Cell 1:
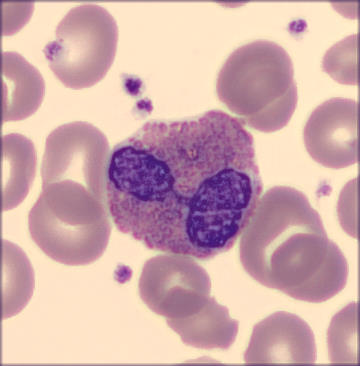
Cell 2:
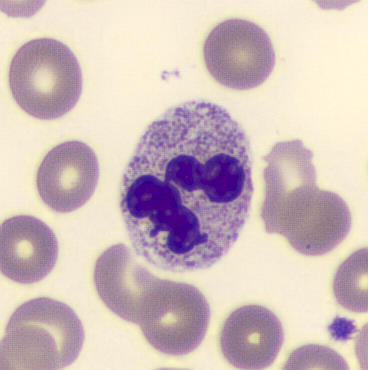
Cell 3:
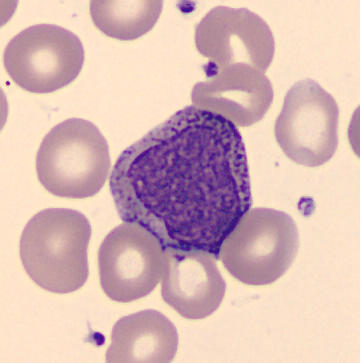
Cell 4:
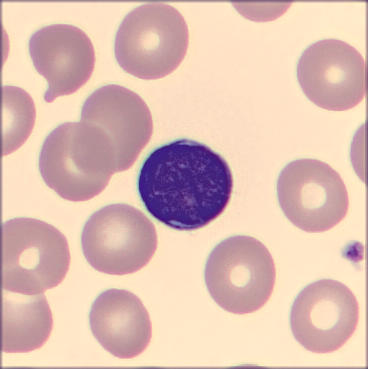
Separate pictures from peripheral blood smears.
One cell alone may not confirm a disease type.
Cell 1: eosinophil
Cell 2: neutrophil
Cell 3: myelocyte
Cell 4: follicular lymphoma cell